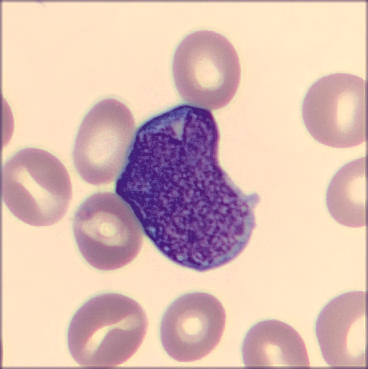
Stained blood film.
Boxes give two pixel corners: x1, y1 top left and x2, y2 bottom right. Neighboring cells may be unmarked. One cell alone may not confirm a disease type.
Lymphoblast: x1=113 y1=104 x2=257 y2=272